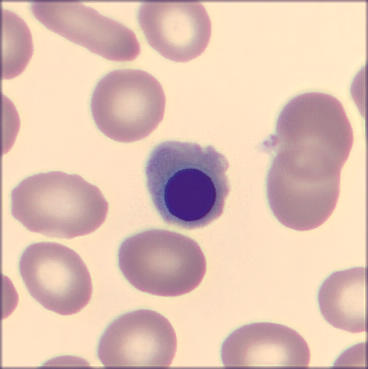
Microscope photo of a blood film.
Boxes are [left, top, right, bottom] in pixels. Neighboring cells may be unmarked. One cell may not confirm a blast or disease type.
Erythroblast: [142, 140, 231, 228]